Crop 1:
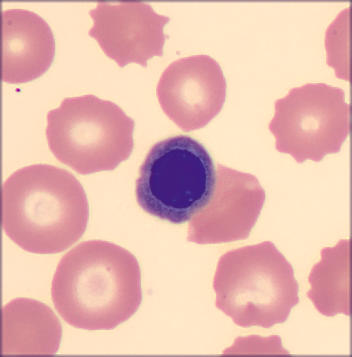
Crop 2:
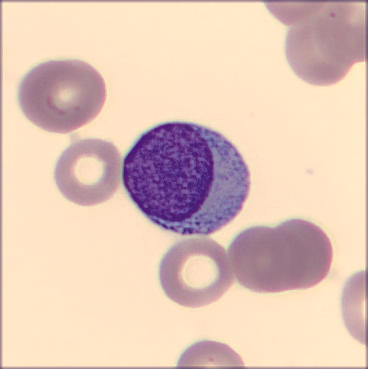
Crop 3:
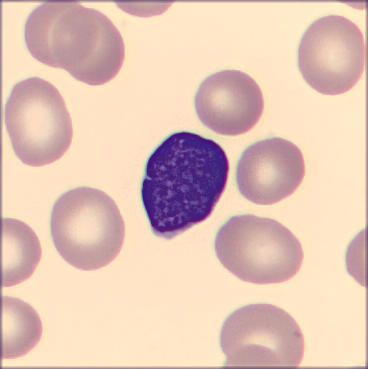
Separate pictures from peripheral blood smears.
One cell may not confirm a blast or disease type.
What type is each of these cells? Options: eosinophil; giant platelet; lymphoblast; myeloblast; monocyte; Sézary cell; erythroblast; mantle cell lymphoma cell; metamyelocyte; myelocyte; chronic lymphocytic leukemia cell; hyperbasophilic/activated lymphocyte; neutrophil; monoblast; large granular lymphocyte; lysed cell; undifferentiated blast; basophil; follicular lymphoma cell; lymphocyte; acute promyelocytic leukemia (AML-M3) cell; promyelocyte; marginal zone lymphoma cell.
Crop 1: erythroblast
Crop 2: lymphocyte
Crop 3: follicular lymphoma cell